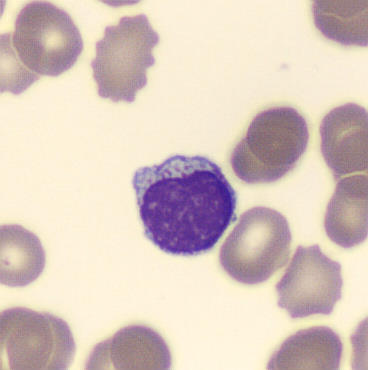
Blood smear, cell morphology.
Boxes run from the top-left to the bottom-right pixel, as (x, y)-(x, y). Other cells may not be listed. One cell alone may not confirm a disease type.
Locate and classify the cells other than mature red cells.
Large granular lymphocyte: (131, 151)-(238, 258)